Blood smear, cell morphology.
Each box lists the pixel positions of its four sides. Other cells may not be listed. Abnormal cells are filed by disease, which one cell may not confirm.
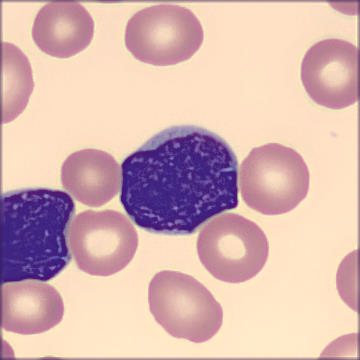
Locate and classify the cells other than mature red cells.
Undifferentiated blast: left=0, top=185, right=76, bottom=280
Undifferentiated blast: left=121, top=122, right=239, bottom=237